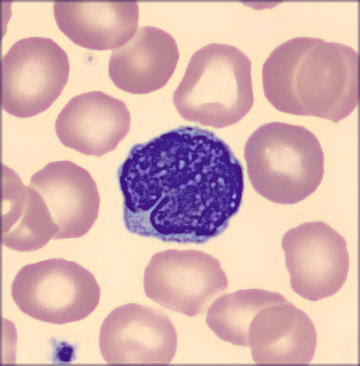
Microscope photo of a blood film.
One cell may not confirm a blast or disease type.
Follicular lymphoma cell.